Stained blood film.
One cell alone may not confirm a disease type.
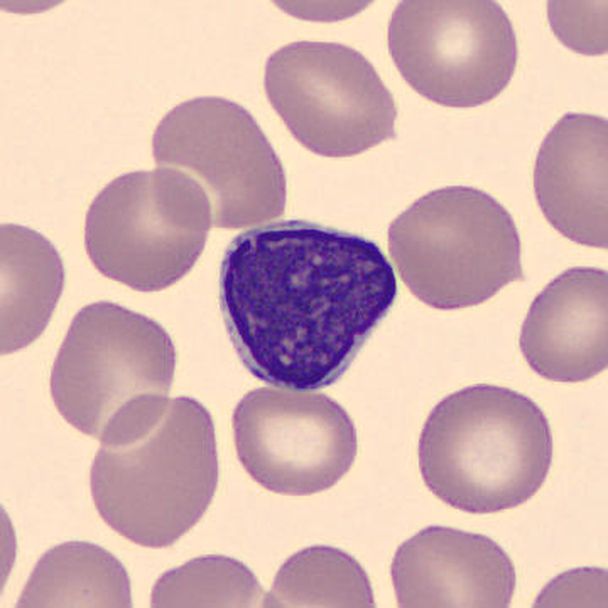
Chronic lymphocytic leukemia cell.